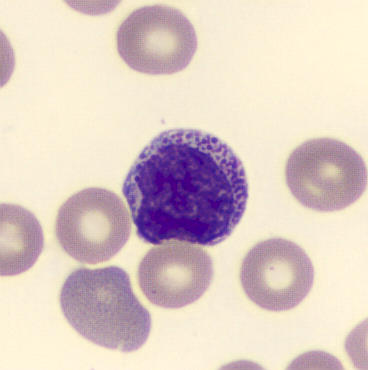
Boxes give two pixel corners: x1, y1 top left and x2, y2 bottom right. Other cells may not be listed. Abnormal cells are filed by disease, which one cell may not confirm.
Microscope photo of a blood film.
Myelocyte: x1=122 y1=125 x2=251 y2=250